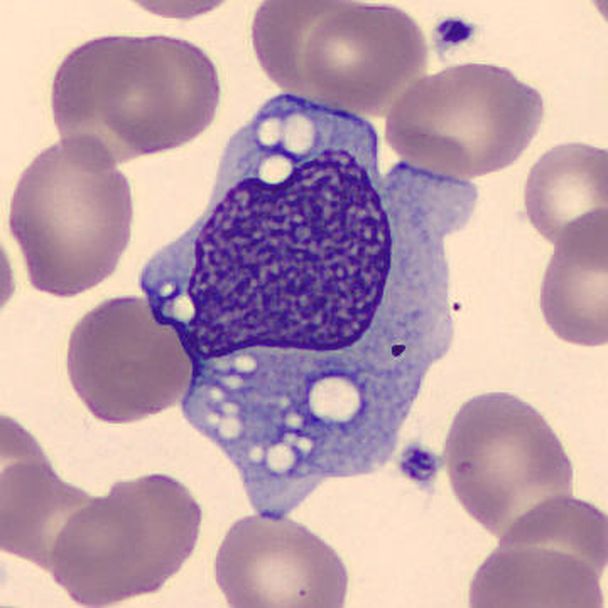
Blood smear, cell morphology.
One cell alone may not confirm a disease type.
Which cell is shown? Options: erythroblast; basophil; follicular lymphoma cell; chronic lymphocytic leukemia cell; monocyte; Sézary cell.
The cell is a monocyte.